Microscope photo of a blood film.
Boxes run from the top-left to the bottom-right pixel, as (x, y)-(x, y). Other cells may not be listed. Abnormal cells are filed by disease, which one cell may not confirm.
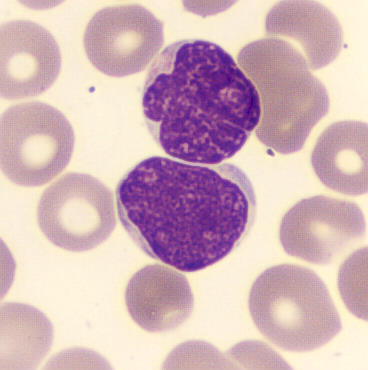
(97, 156)-(291, 299): myeloblast
(140, 36)-(259, 166): myeloblast